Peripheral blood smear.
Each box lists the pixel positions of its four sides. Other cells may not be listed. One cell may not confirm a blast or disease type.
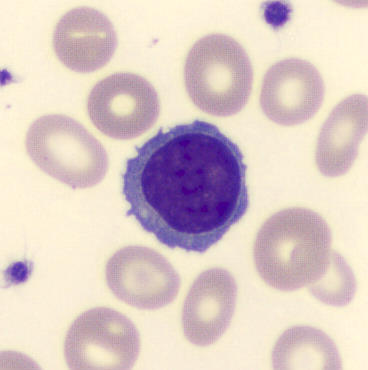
left=119, top=117, right=254, bottom=256: lymphocyte